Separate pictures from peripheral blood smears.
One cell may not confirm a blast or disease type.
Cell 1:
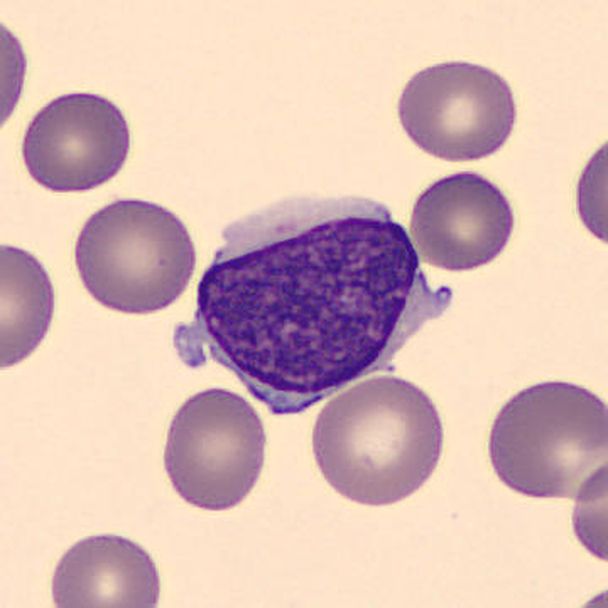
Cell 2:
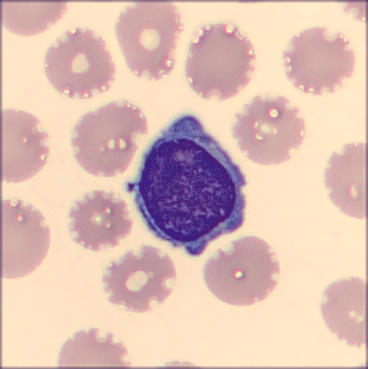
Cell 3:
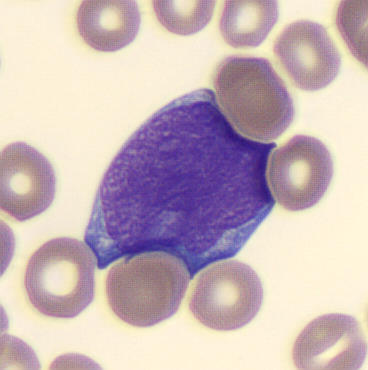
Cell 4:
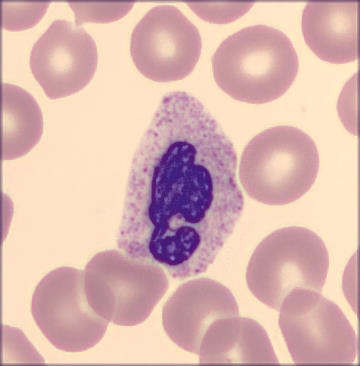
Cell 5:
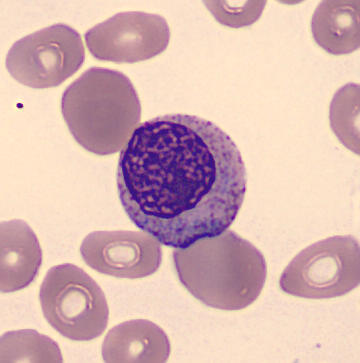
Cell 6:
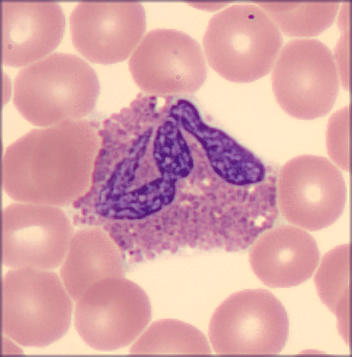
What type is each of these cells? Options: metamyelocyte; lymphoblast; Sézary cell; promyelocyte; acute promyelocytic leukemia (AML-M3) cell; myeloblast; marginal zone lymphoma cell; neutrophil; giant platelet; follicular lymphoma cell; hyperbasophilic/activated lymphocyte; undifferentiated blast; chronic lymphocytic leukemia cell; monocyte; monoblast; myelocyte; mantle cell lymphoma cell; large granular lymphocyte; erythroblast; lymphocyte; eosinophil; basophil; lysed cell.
Cell 1: marginal zone lymphoma cell
Cell 2: lymphocyte
Cell 3: undifferentiated blast
Cell 4: neutrophil
Cell 5: myelocyte
Cell 6: eosinophil